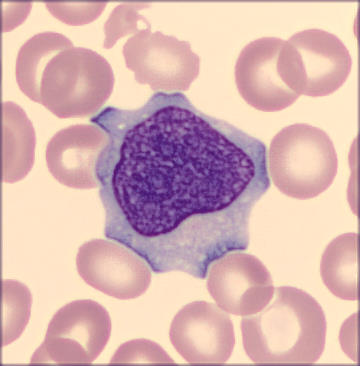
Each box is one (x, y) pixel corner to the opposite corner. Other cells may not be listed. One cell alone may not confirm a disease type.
Stained blood film.
Hyperbasophilic/activated lymphocyte: (92, 88) to (270, 279)